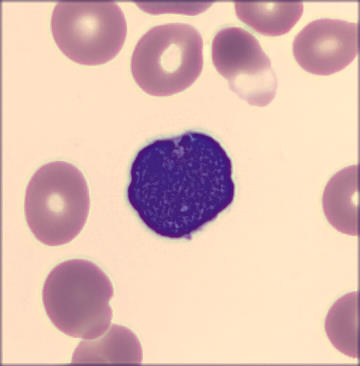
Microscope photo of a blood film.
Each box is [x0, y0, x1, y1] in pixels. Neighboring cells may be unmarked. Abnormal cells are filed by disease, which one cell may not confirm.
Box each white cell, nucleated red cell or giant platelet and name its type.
Lymphoblast: [125, 127, 235, 240]